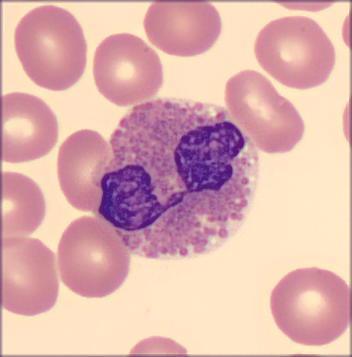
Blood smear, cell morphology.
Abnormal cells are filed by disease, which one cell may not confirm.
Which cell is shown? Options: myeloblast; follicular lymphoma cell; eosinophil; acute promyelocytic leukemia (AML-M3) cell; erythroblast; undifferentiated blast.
Eosinophil.